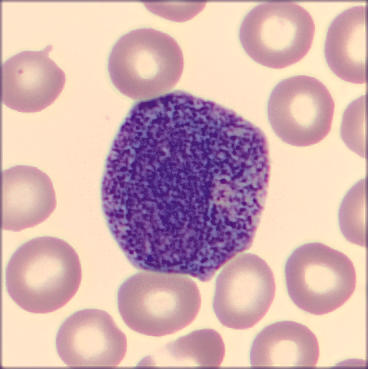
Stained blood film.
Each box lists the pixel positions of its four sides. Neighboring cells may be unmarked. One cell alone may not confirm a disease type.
left=98, top=89, right=270, bottom=284: promyelocyte